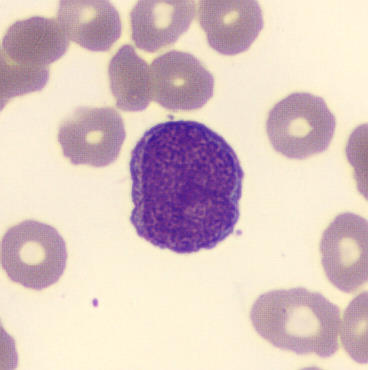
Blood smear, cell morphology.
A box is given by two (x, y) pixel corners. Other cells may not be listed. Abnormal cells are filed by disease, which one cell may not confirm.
Acute promyelocytic leukemia (AML-M3) cell: (126, 117)-(247, 258)